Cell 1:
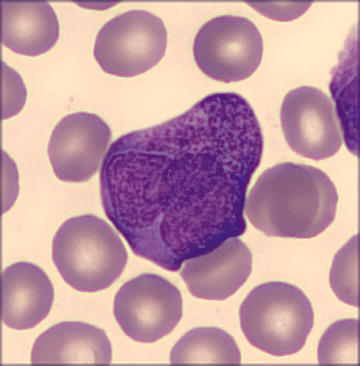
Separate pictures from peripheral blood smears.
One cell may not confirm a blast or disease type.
Acute promyelocytic leukemia (AML-M3) cell.
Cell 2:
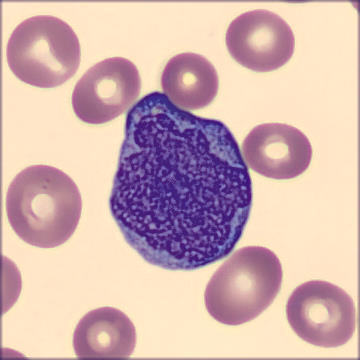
Acute promyelocytic leukemia (AML-M3) cell.
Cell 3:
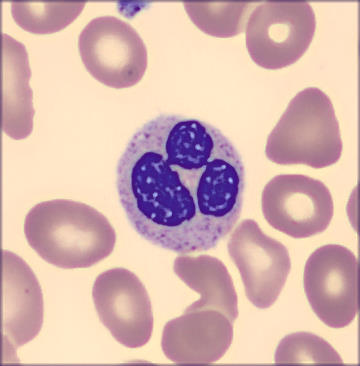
Neutrophil.
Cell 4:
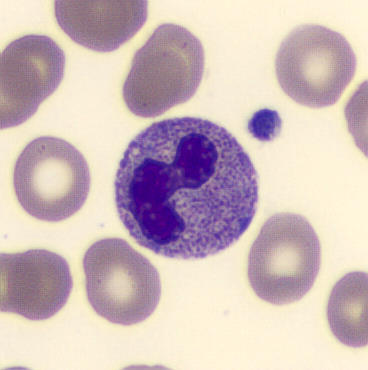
Neutrophil.
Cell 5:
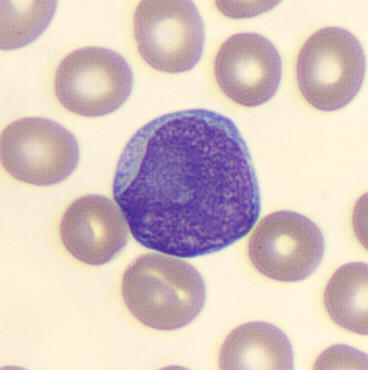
Myeloblast.
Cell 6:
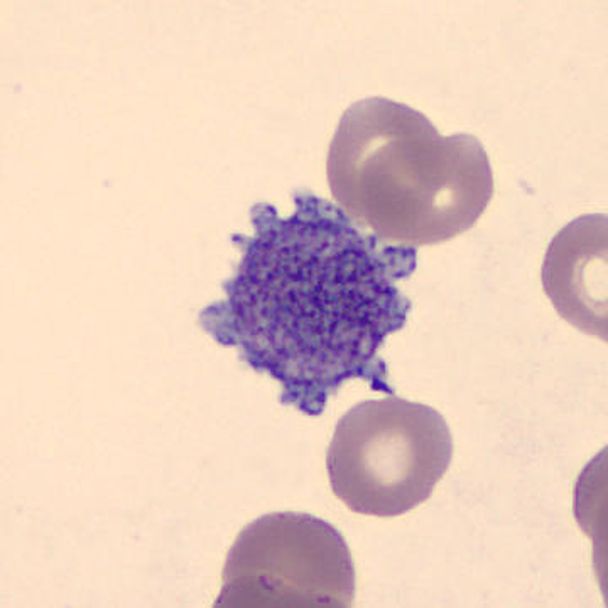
Giant platelet.